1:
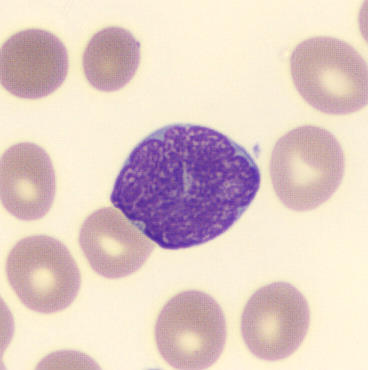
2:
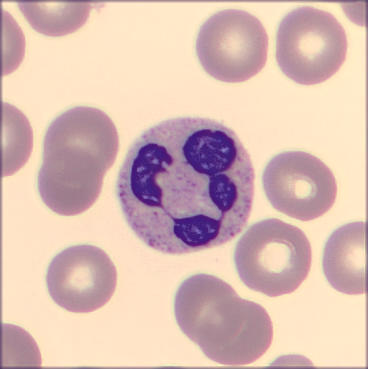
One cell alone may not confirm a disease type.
Stained blood films; one typed cell per picture, not always from one patient.
1: mantle cell lymphoma cell
2: neutrophil